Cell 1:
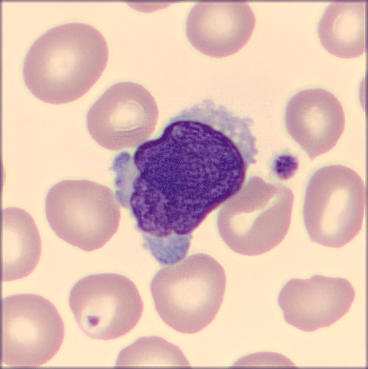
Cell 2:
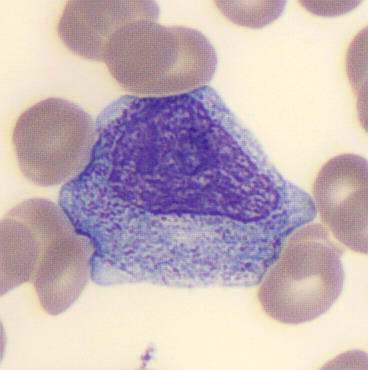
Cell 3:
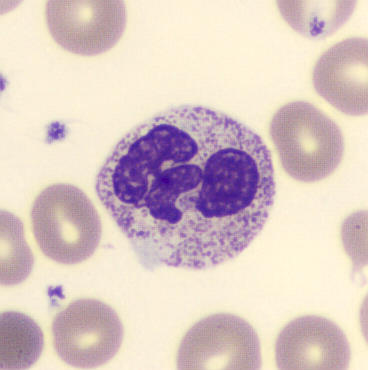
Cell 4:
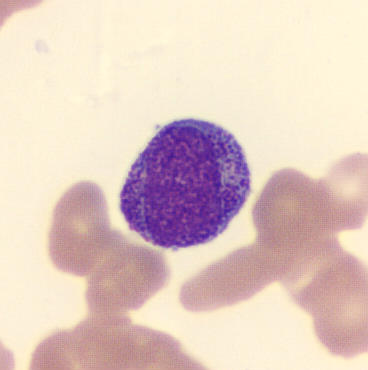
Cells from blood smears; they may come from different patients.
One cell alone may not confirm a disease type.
Cell 1: Sézary cell
Cell 2: promyelocyte
Cell 3: neutrophil
Cell 4: acute promyelocytic leukemia (AML-M3) cell